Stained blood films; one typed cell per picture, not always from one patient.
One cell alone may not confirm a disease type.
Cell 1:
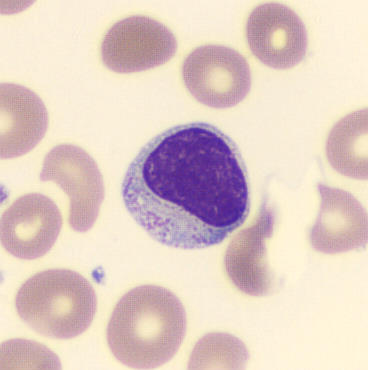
Large granular lymphocyte.
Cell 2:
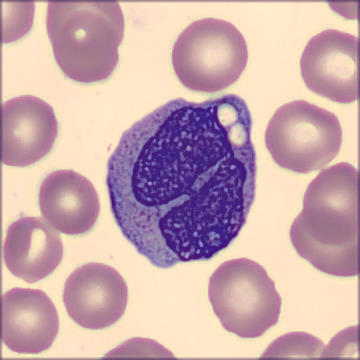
Acute promyelocytic leukemia (AML-M3) cell.
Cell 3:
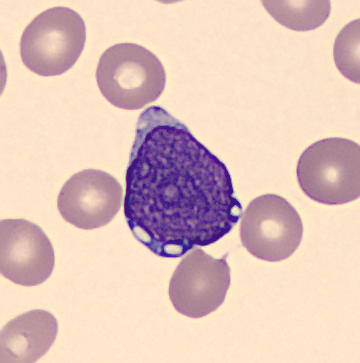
Lymphoblast.
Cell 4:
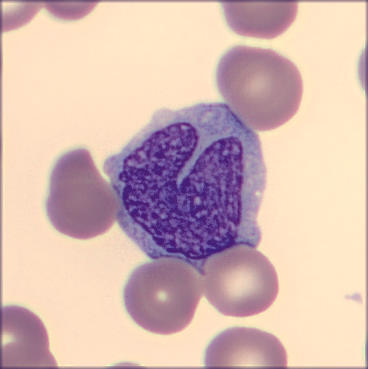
Monocyte.
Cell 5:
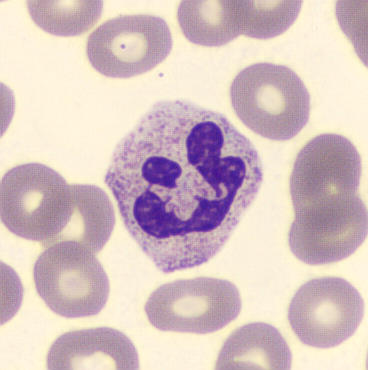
Neutrophil.
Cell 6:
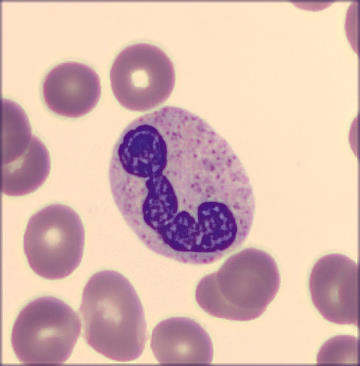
Neutrophil.